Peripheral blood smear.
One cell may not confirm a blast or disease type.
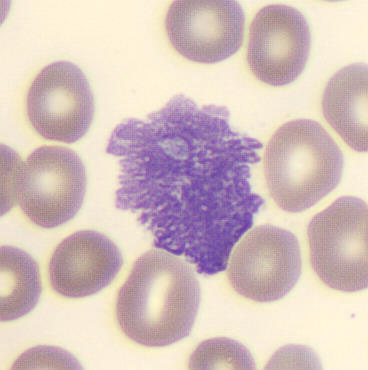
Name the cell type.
The cell is a lysed cell.